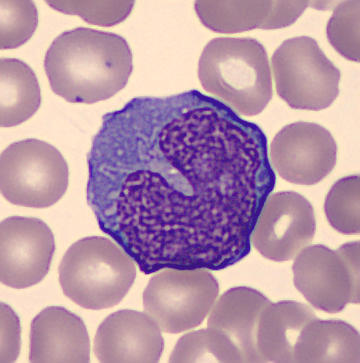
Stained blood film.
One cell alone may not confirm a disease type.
Hyperbasophilic/activated lymphocyte.